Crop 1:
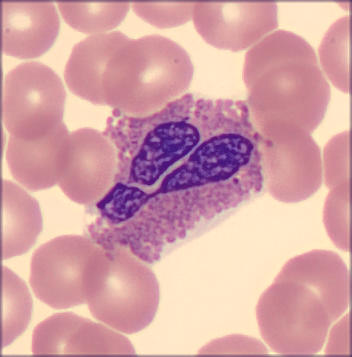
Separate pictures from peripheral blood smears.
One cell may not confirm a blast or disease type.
Eosinophil.
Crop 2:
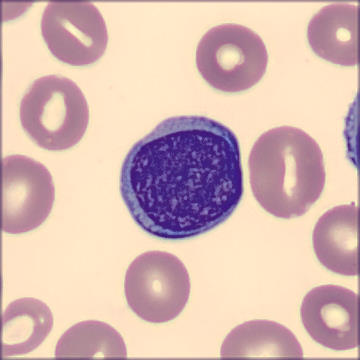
Mantle cell lymphoma cell.
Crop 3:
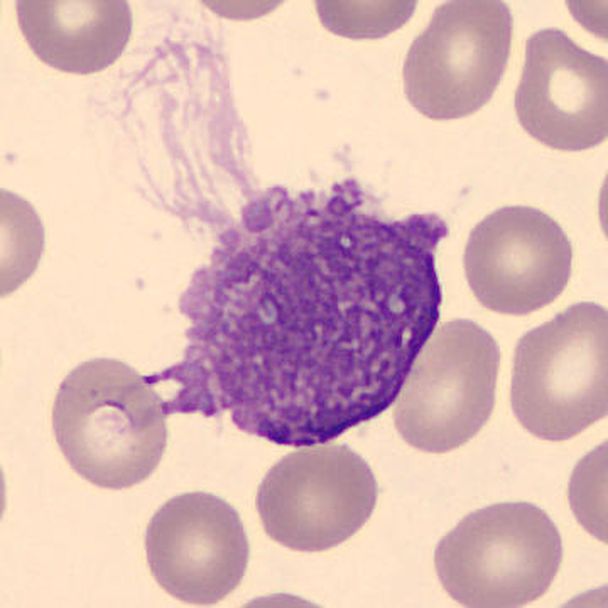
Lysed cell.
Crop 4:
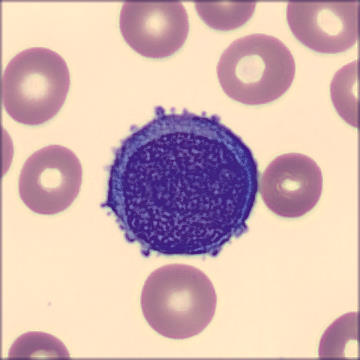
Acute promyelocytic leukemia (AML-M3) cell.